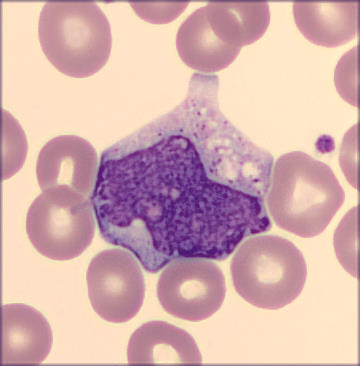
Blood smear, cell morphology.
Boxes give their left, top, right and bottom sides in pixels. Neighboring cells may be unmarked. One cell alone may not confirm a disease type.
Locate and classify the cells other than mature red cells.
Monocyte: left=87, top=97, right=273, bottom=276